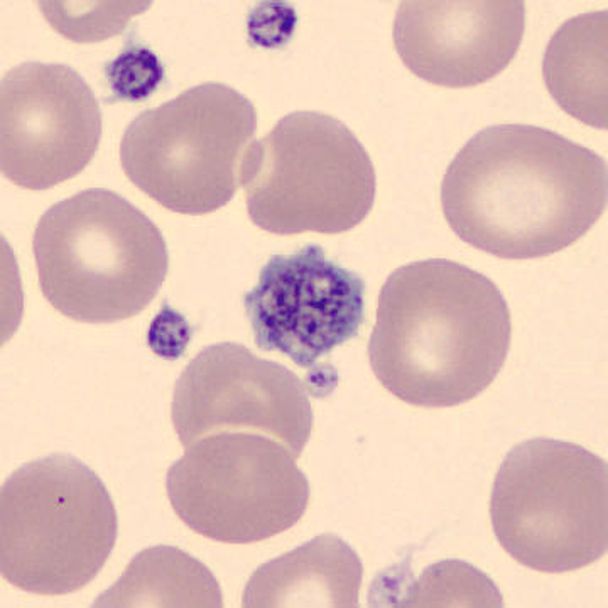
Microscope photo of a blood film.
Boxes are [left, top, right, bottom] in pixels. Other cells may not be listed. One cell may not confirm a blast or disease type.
Giant platelet: [244, 248, 367, 363]